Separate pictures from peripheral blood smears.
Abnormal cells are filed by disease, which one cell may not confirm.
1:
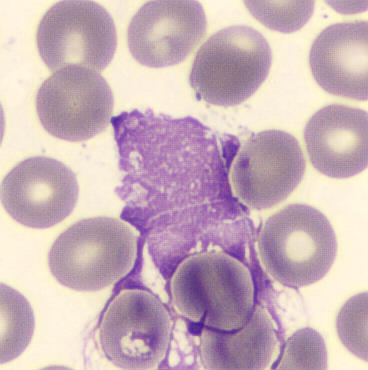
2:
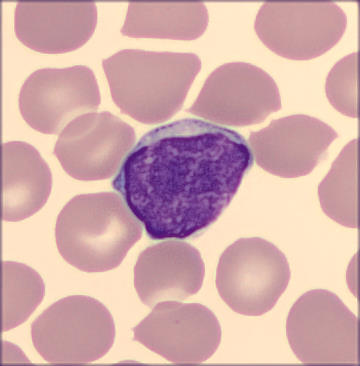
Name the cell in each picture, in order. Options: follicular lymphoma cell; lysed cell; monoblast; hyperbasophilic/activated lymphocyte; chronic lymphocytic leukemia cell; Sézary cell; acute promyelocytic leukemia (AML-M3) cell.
1: lysed cell
2: chronic lymphocytic leukemia cell